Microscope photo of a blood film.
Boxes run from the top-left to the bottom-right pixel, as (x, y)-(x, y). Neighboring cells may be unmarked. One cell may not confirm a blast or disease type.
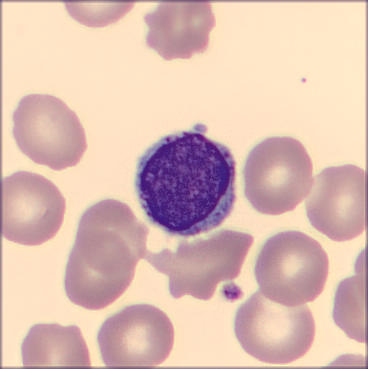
(133, 125)-(236, 238): lymphocyte